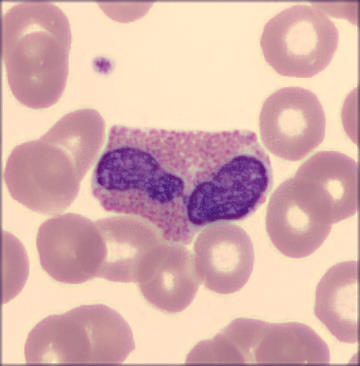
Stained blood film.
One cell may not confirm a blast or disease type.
Cell type: eosinophil.